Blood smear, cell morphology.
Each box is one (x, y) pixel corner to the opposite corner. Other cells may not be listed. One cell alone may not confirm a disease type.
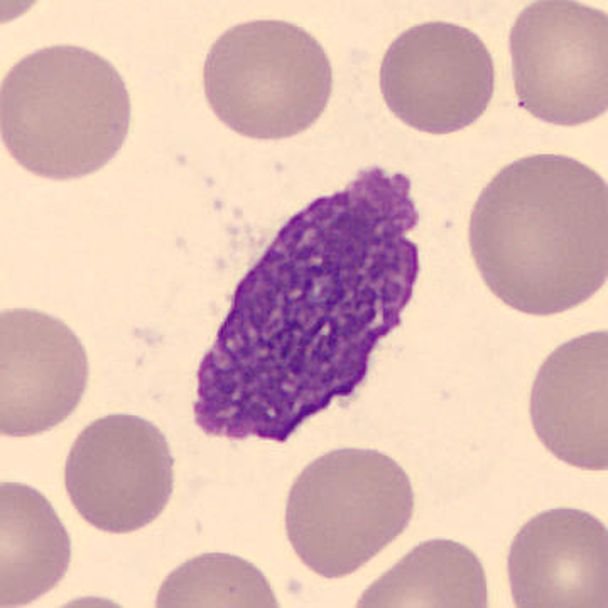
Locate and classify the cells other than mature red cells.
Lysed cell: (193, 170) to (425, 447)